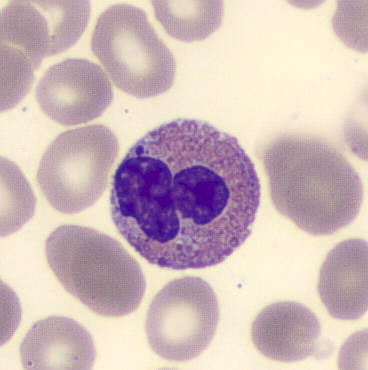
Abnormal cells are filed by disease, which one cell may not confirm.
Peripheral blood smear.
Cell type: eosinophil.